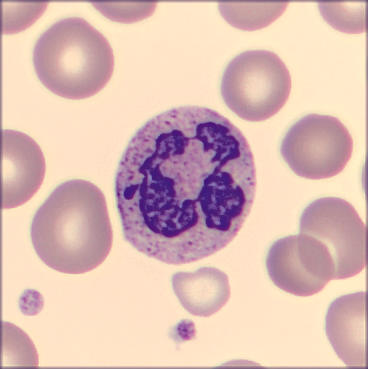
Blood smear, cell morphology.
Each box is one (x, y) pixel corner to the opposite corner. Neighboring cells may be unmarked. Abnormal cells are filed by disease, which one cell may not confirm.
Neutrophil: (113, 105) to (258, 267)